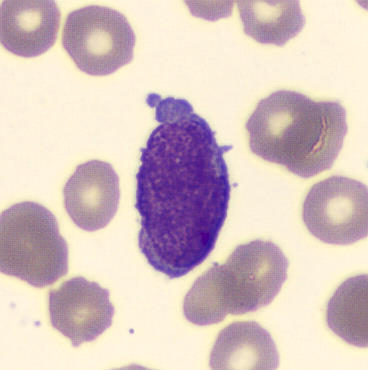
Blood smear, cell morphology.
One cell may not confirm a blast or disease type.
Classified as an acute promyelocytic leukemia (AML-M3) cell.